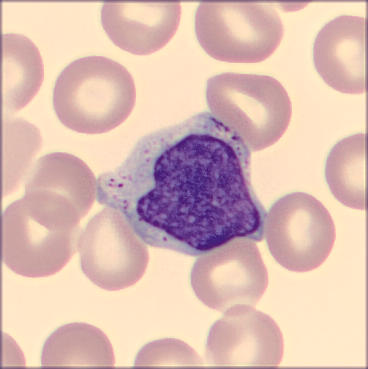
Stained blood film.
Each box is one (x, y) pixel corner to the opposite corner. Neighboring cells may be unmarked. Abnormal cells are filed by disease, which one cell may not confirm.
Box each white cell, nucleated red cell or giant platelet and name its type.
Large granular lymphocyte: (99, 108) to (265, 260)